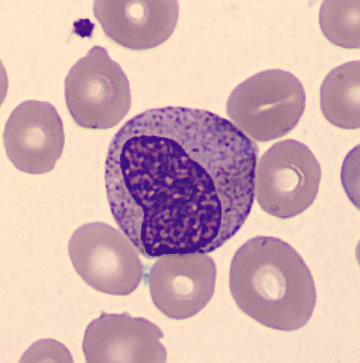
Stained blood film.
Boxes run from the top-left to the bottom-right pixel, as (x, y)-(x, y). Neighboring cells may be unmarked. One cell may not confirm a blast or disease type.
(102, 102)-(256, 257): metamyelocyte